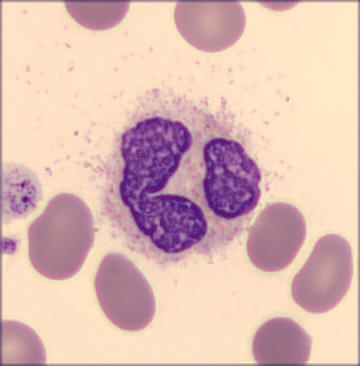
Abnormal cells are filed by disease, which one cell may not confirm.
Stained blood film.
This is a lysed cell.